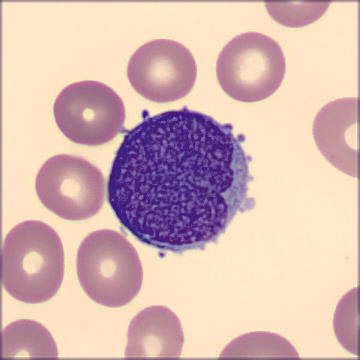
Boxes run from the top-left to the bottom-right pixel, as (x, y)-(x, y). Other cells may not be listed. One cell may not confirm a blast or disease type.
Microscope photo of a blood film.
(103, 107)-(252, 255): acute promyelocytic leukemia (AML-M3) cell